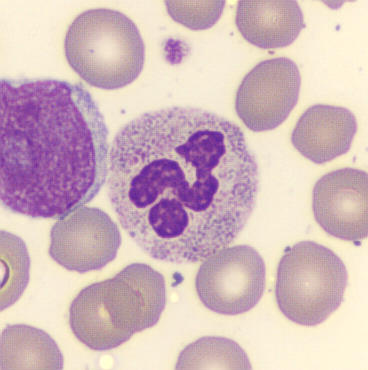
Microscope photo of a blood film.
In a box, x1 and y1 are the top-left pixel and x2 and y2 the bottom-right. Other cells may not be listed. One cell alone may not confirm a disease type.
x1=105 y1=102 x2=259 y2=265: neutrophil